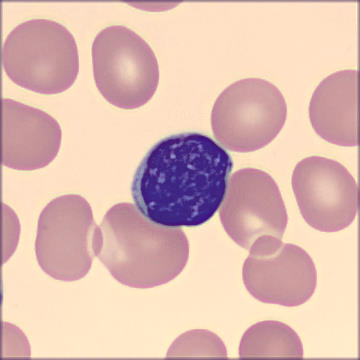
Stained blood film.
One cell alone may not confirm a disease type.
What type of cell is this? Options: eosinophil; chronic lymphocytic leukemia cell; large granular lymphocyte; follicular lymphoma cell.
Chronic lymphocytic leukemia cell.